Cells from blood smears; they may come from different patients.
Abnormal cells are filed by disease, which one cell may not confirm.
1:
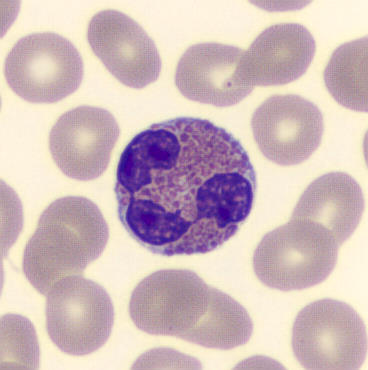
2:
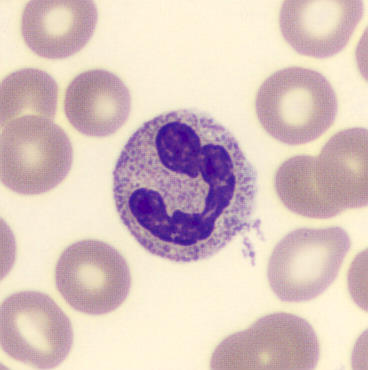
1: eosinophil
2: neutrophil